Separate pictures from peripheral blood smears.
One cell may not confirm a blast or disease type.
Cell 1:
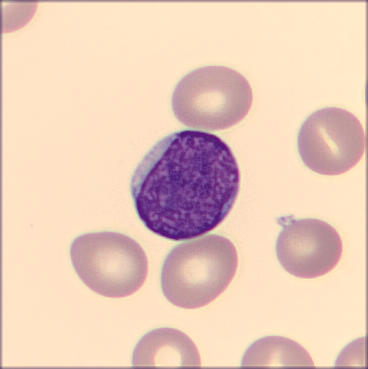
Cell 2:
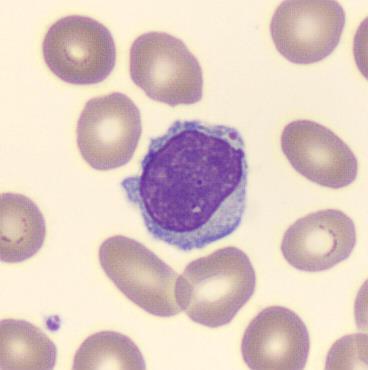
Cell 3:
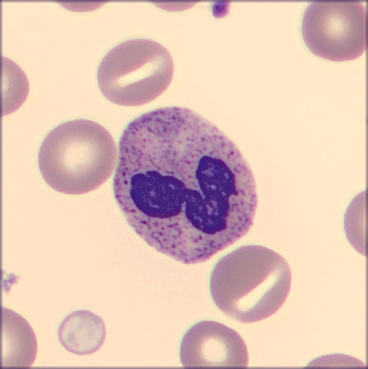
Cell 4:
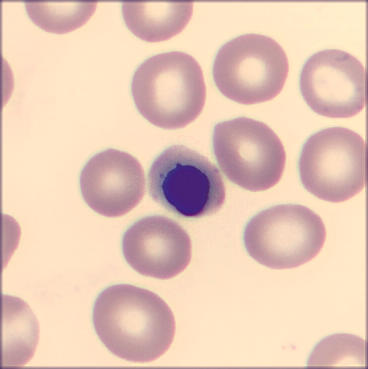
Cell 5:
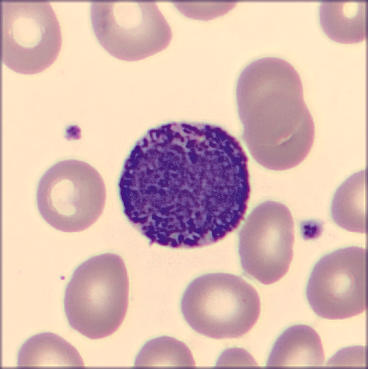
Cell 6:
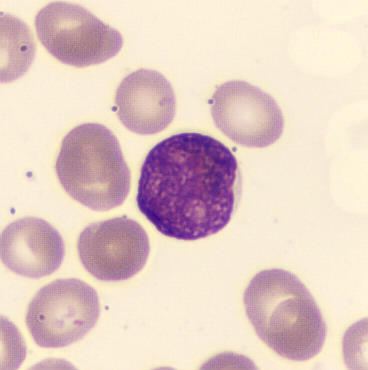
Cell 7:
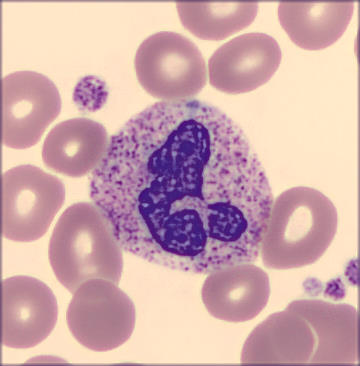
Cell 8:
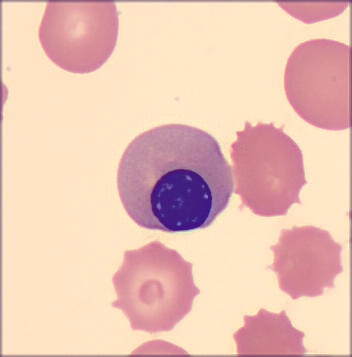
Cell 1: lymphocyte
Cell 2: large granular lymphocyte
Cell 3: neutrophil
Cell 4: erythroblast
Cell 5: basophil
Cell 6: lymphoblast
Cell 7: neutrophil
Cell 8: erythroblast